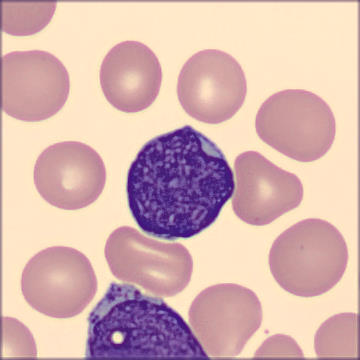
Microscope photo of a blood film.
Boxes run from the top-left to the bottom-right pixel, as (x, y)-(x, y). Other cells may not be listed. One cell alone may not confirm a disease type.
Undifferentiated blast: (64, 270)-(201, 360)
Undifferentiated blast: (124, 123)-(234, 243)